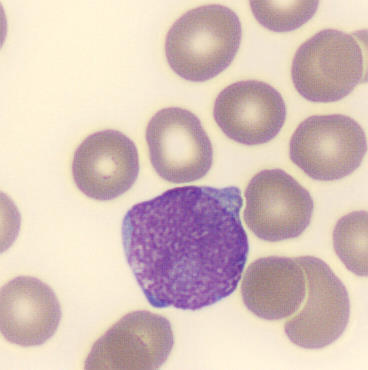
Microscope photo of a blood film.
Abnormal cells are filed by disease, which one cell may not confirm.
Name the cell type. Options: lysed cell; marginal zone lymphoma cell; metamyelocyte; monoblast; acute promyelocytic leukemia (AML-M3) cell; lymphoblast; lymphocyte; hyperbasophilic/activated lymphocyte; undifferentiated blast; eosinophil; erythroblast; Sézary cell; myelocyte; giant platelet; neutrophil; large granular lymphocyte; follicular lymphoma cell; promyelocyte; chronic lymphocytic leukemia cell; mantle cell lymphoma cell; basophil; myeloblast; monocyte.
The cell is an undifferentiated blast.